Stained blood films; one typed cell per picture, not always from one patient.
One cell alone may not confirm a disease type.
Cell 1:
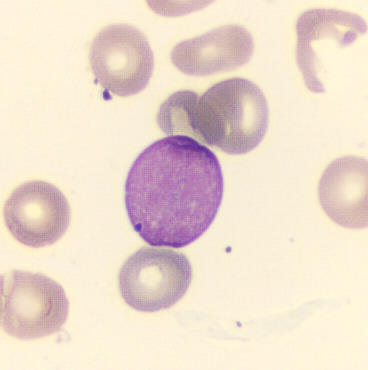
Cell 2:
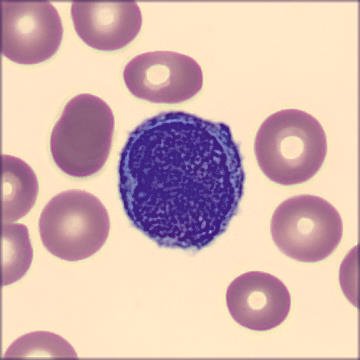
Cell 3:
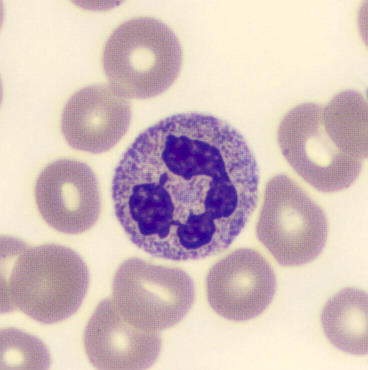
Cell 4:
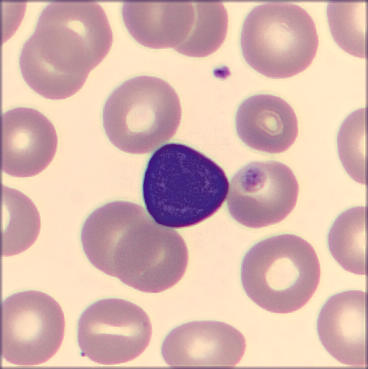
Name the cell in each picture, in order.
Cell 1: lymphoblast
Cell 2: acute promyelocytic leukemia (AML-M3) cell
Cell 3: neutrophil
Cell 4: follicular lymphoma cell